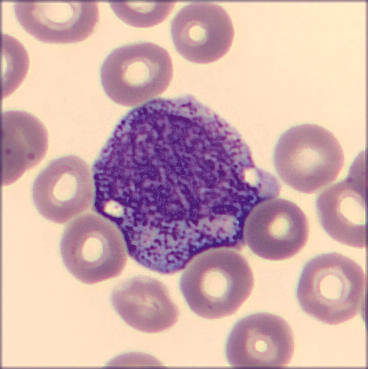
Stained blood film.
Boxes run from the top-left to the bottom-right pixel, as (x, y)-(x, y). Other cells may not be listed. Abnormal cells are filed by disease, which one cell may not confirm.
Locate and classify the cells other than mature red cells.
Myelocyte: (89, 92)-(269, 278)